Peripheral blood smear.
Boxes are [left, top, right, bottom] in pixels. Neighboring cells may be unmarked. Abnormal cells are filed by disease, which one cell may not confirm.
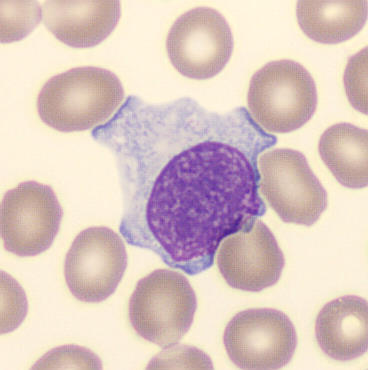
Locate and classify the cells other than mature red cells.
Hyperbasophilic/activated lymphocyte: [100, 92, 272, 281]